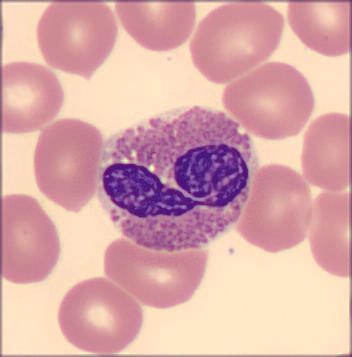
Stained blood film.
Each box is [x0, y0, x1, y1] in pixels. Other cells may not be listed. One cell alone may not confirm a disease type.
[98, 103, 258, 252]: eosinophil